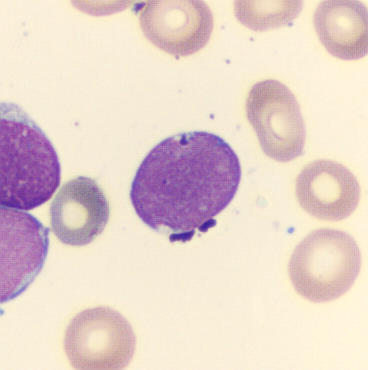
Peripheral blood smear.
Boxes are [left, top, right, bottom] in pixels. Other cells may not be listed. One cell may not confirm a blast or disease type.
[128, 127, 243, 243]: lymphoblast